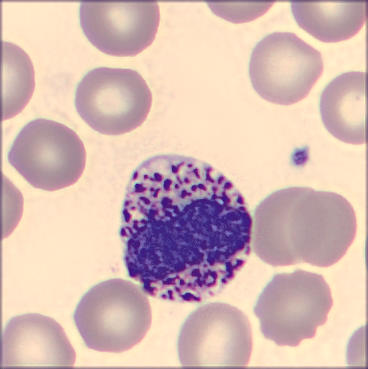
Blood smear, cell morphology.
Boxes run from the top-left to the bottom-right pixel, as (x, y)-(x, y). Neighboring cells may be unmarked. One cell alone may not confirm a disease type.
(115, 154)-(253, 306): basophil